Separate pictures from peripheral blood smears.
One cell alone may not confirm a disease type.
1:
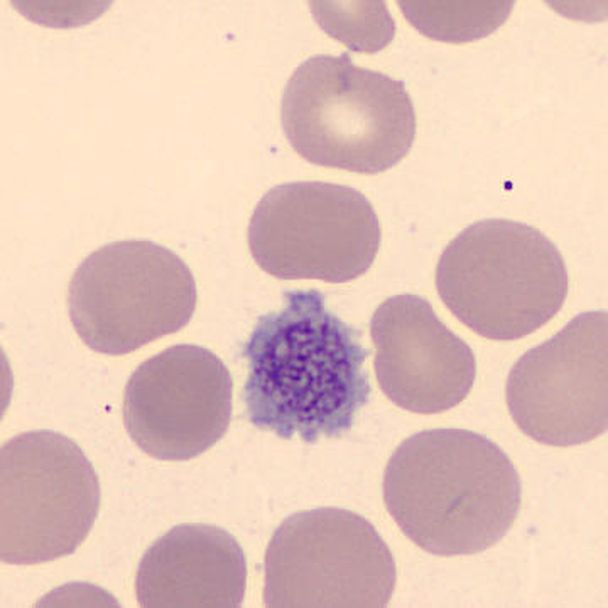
Giant platelet.
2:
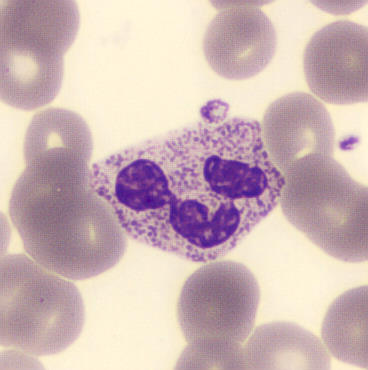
Neutrophil.
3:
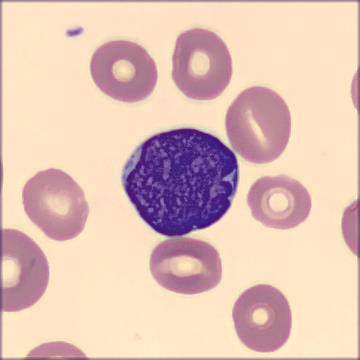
Lymphoblast.
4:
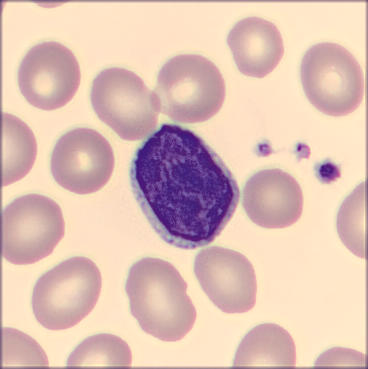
Chronic lymphocytic leukemia cell.
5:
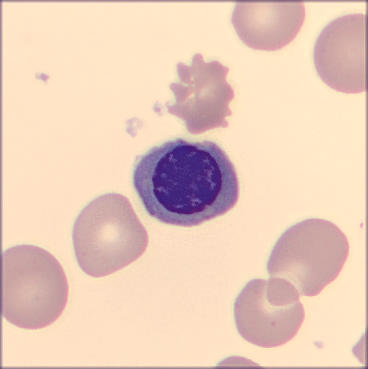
Erythroblast.
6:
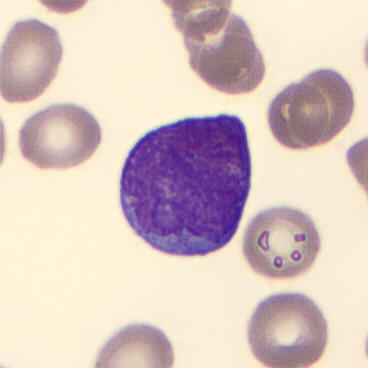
Acute promyelocytic leukemia (AML-M3) cell.